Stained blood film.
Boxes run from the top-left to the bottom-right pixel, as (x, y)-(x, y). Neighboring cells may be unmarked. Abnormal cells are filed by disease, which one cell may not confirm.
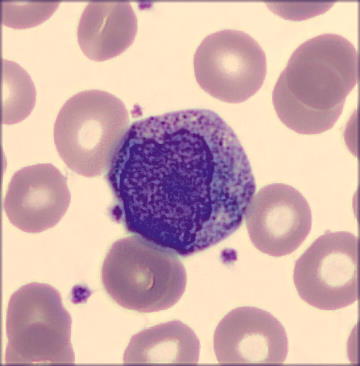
Myelocyte: (105, 105)-(256, 255)